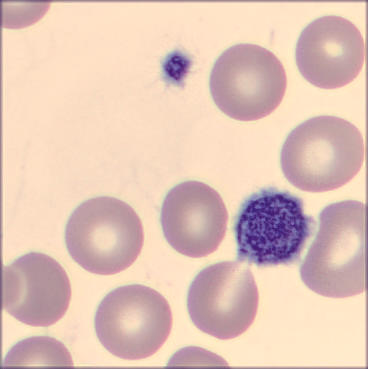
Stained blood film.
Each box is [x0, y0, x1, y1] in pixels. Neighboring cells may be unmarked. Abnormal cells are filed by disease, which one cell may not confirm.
Giant platelet: [232, 188, 314, 266]